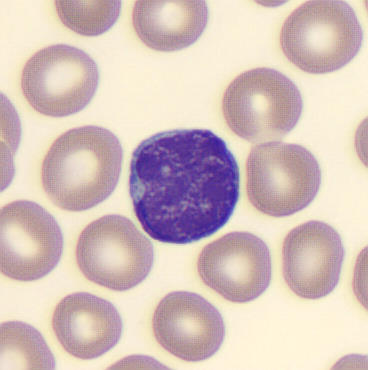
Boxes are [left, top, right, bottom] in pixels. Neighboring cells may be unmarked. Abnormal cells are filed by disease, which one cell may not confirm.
Peripheral blood smear.
Lymphoblast: [127, 125, 242, 245]